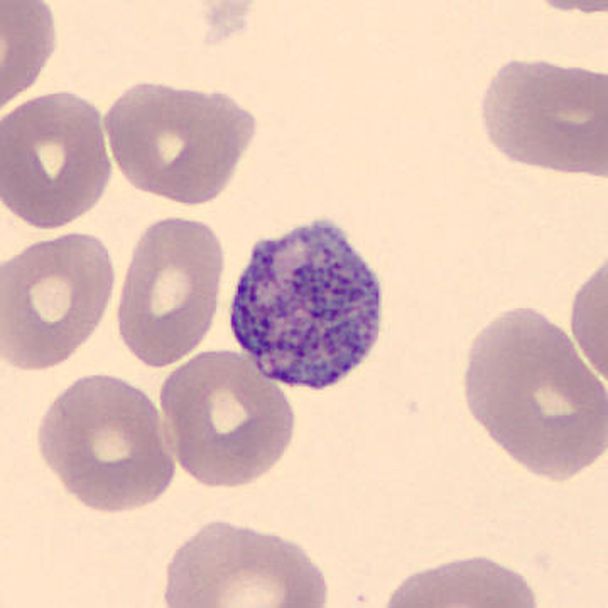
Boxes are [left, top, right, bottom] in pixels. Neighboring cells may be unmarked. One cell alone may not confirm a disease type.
Peripheral blood smear.
Giant platelet: [229, 218, 384, 391]